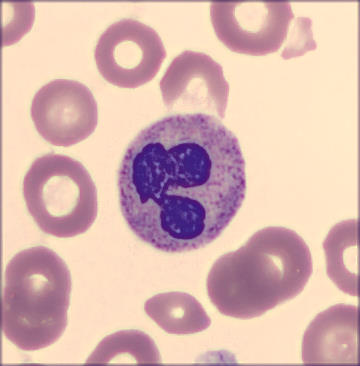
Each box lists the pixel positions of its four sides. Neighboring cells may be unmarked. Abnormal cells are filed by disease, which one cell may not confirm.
Peripheral blood smear.
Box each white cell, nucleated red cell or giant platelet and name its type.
Neutrophil: left=116, top=113, right=249, bottom=255